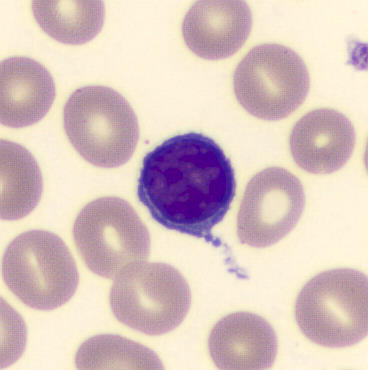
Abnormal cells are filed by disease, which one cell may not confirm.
Stained blood film.
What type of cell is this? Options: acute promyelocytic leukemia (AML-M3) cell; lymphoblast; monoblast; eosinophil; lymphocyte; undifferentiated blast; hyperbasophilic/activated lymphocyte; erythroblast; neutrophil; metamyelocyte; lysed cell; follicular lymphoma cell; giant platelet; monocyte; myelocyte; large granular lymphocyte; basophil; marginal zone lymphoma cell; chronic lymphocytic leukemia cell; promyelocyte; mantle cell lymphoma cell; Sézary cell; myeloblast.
Lymphocyte.